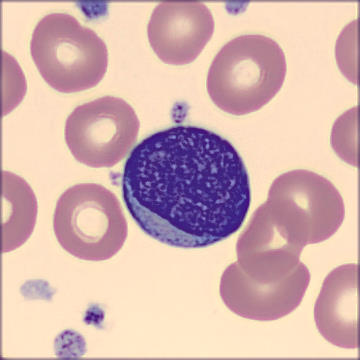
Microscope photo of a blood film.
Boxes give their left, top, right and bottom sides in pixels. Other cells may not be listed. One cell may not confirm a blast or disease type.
Monoblast: left=126, top=117, right=257, bottom=247